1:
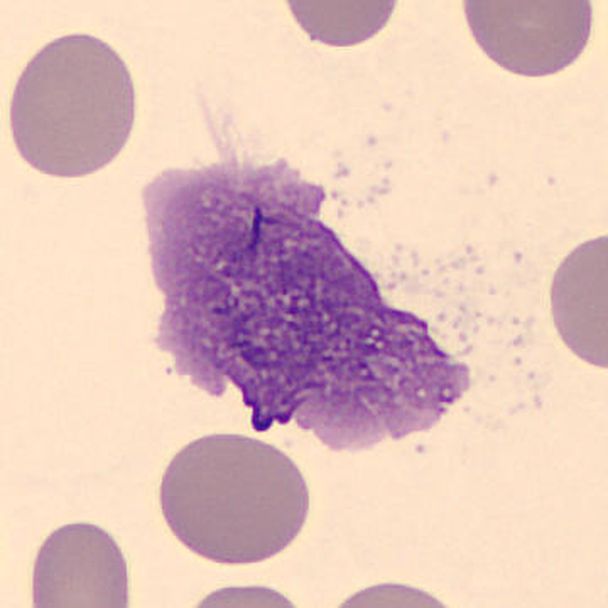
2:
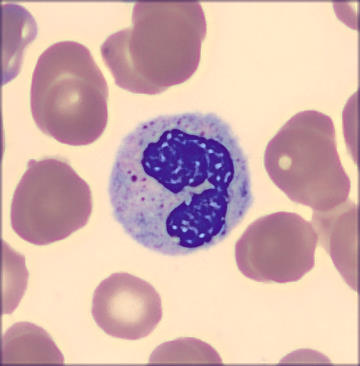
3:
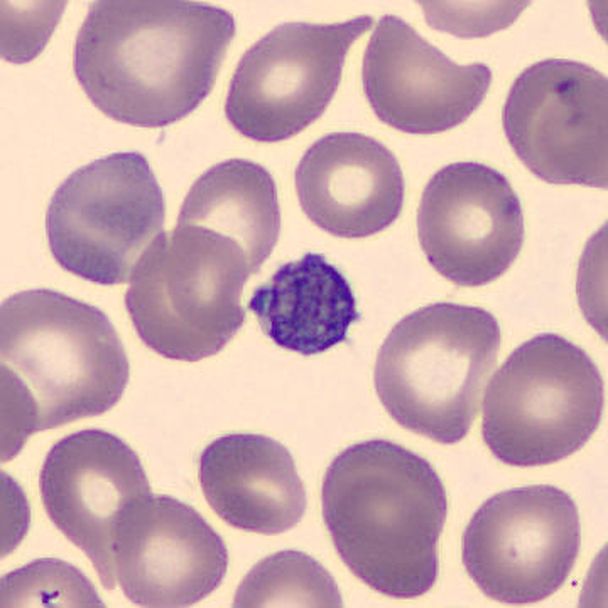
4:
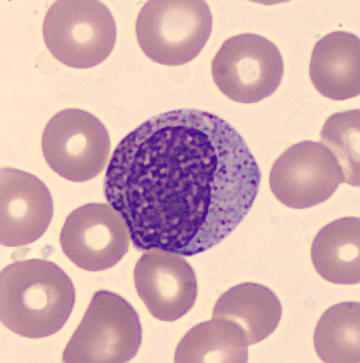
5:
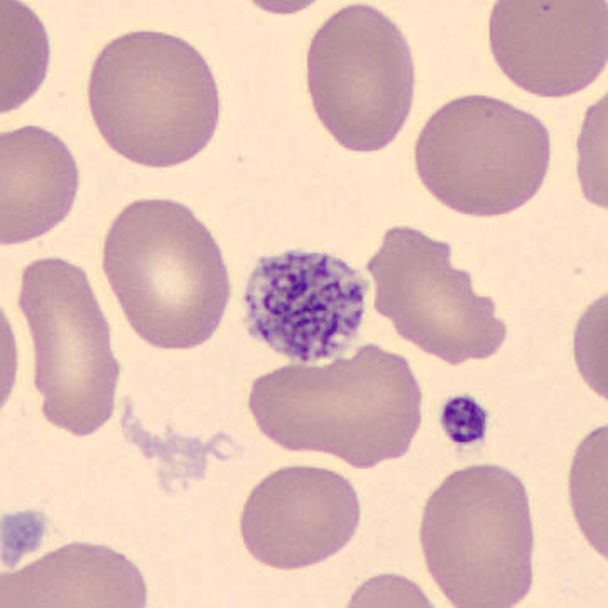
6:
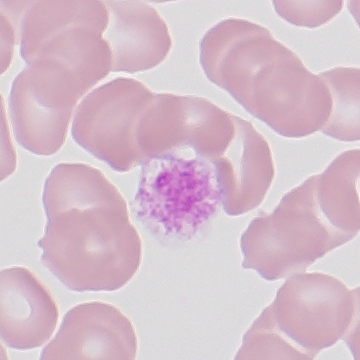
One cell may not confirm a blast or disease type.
Stained blood films; one typed cell per picture, not always from one patient.
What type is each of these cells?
1: lysed cell
2: neutrophil
3: giant platelet
4: myelocyte
5: giant platelet
6: giant platelet